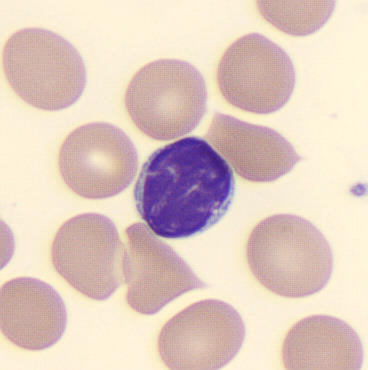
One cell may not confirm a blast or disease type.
Peripheral blood smear.
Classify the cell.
The cell is a chronic lymphocytic leukemia cell.